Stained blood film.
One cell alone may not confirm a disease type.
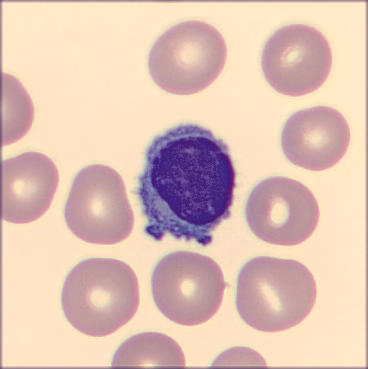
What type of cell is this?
Lymphocyte.